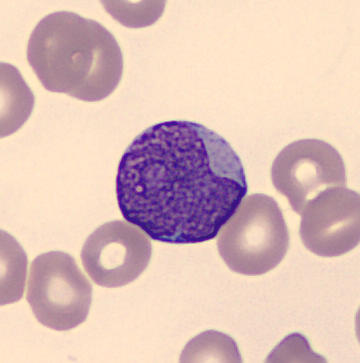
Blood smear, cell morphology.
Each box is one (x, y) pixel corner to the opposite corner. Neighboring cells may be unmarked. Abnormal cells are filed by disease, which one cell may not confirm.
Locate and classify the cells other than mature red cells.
Myeloblast: (113, 118) to (249, 245)